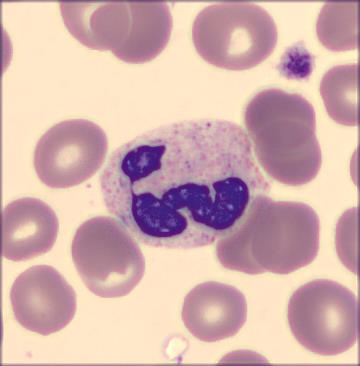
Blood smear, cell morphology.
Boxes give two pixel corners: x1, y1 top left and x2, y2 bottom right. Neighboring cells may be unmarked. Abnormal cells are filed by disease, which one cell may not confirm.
x1=100 y1=117 x2=255 y2=252: neutrophil